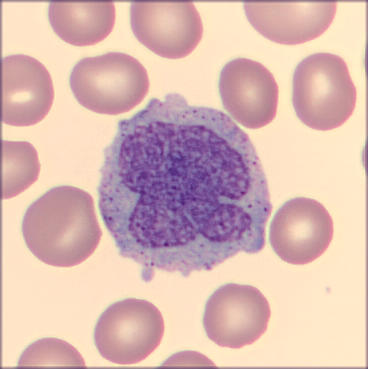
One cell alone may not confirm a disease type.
Stained blood film.
Monocyte.